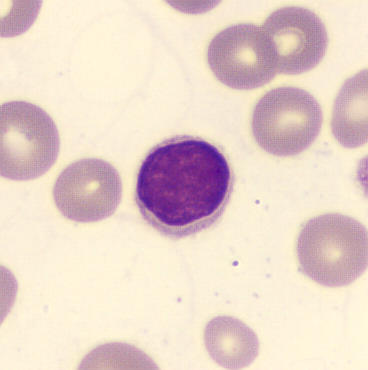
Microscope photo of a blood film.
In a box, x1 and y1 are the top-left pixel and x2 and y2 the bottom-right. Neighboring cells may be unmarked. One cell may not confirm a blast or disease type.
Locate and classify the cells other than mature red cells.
Lymphocyte: x1=133 y1=133 x2=235 y2=240